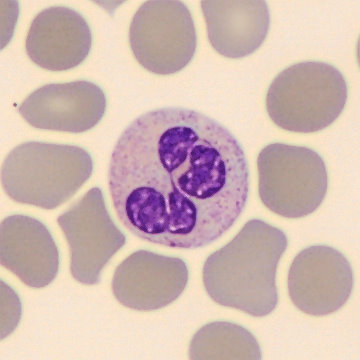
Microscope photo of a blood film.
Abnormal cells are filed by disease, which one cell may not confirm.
Neutrophil.